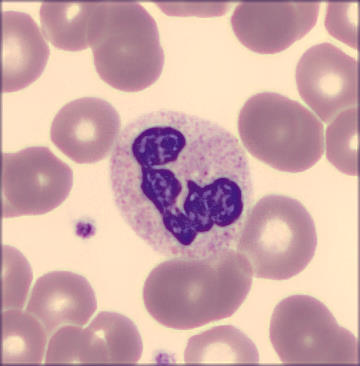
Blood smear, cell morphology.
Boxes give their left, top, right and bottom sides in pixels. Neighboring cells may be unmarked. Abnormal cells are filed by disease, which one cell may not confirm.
Neutrophil: left=107, top=108, right=252, bottom=263